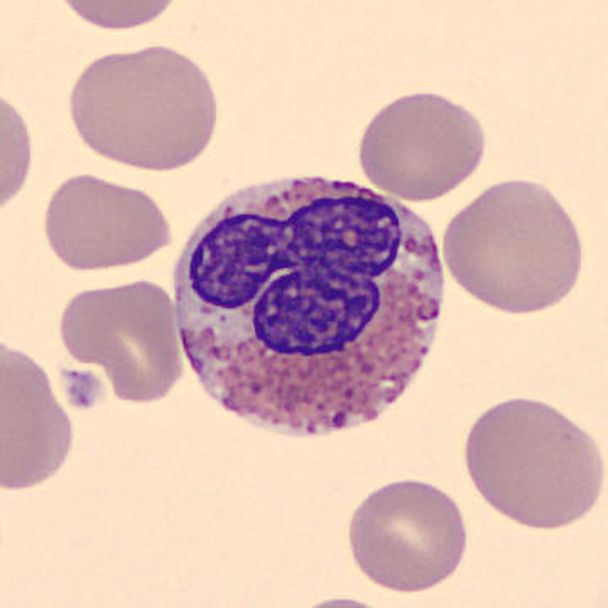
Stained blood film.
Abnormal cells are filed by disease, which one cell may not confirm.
Eosinophil.